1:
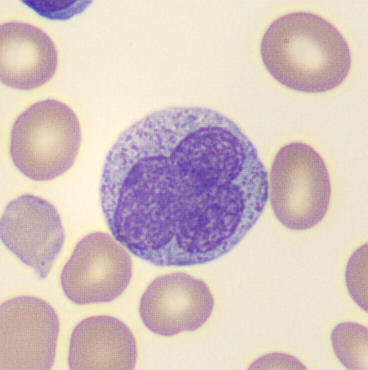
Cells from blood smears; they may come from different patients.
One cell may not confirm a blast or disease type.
Monocyte.
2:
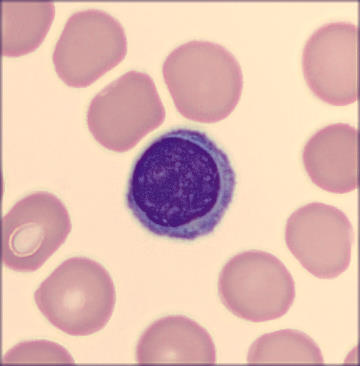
Lymphocyte.
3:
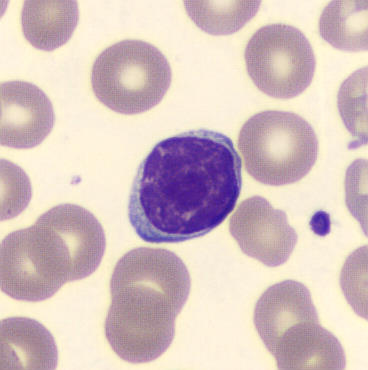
Chronic lymphocytic leukemia cell.
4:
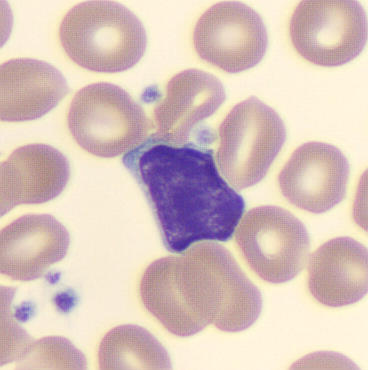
Chronic lymphocytic leukemia cell.